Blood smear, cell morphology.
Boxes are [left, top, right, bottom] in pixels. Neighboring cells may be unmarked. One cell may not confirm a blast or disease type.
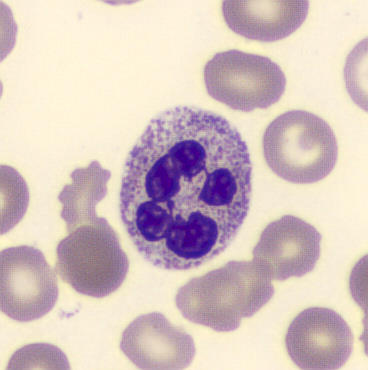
[115, 103, 258, 273]: neutrophil